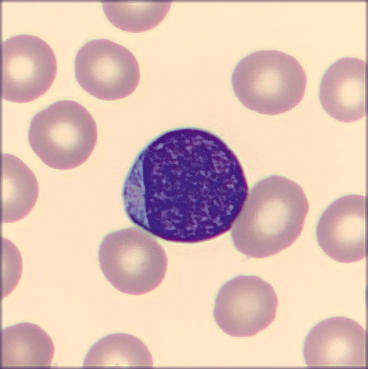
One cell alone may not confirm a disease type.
Blood smear, cell morphology.
Lymphoblast.